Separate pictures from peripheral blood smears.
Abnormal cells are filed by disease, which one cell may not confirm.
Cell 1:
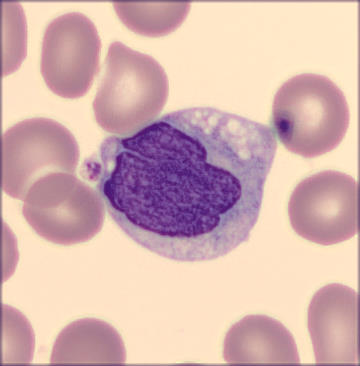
Monocyte.
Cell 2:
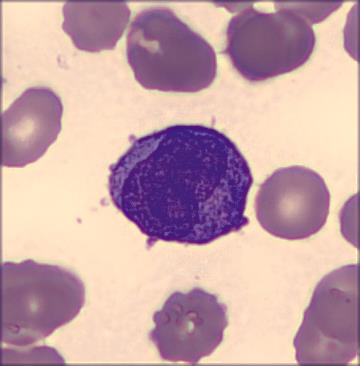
Acute promyelocytic leukemia (AML-M3) cell.
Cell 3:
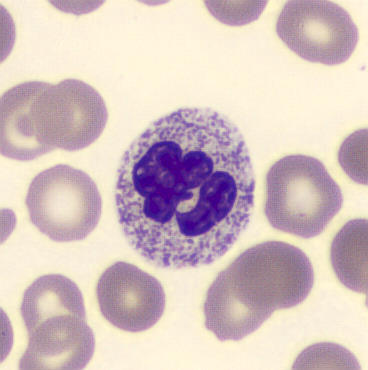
Neutrophil.